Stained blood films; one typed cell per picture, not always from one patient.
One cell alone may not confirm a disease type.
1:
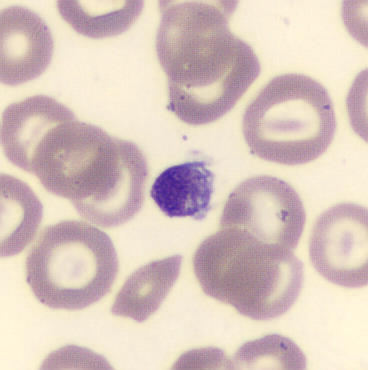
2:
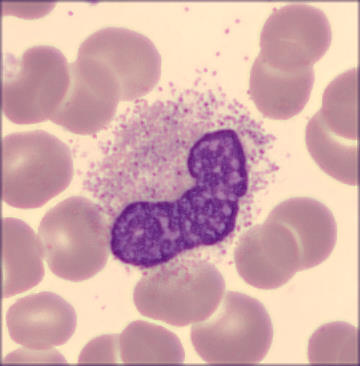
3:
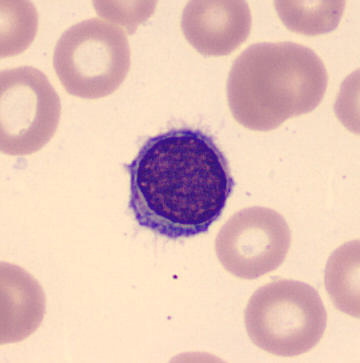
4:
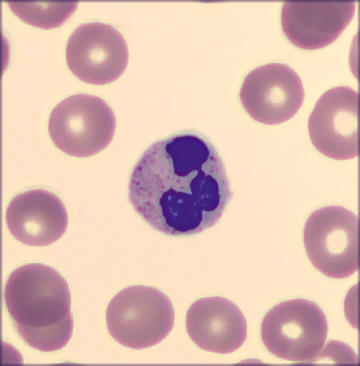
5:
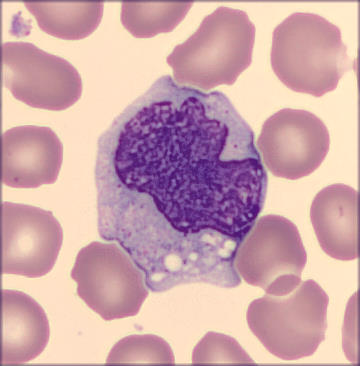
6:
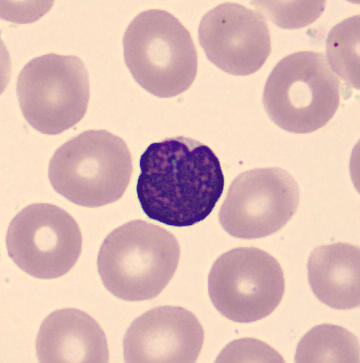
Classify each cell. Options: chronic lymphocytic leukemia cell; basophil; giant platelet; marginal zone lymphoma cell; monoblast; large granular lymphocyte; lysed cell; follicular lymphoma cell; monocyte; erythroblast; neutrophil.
1: giant platelet
2: lysed cell
3: marginal zone lymphoma cell
4: neutrophil
5: monocyte
6: follicular lymphoma cell